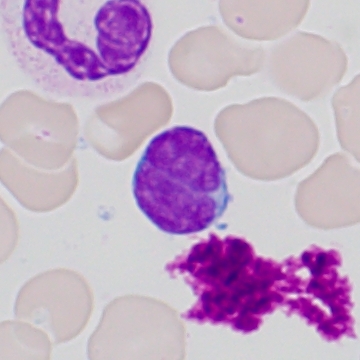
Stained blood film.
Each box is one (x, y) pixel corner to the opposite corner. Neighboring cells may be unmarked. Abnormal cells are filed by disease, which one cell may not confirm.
(1, 0) to (157, 97): neutrophil
(129, 121) to (235, 238): follicular lymphoma cell